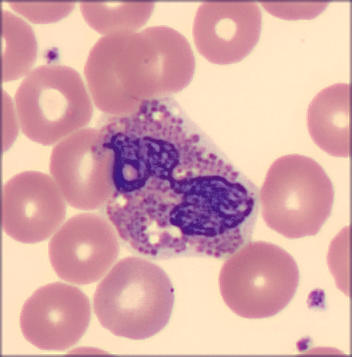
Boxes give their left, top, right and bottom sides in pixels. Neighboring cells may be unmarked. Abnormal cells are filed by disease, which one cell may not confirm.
Stained blood film.
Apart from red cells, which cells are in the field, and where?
Eosinophil: left=96, top=97, right=259, bottom=262